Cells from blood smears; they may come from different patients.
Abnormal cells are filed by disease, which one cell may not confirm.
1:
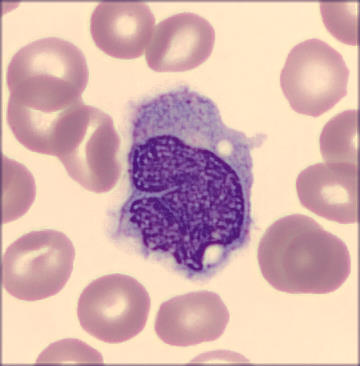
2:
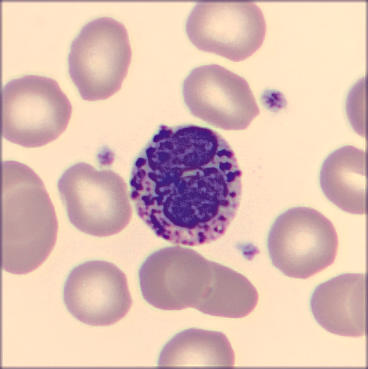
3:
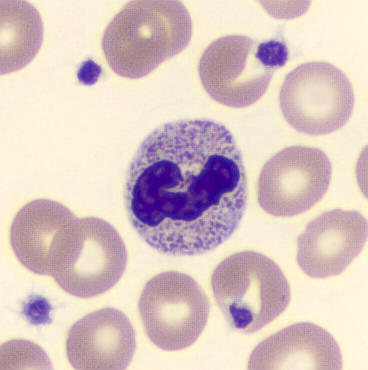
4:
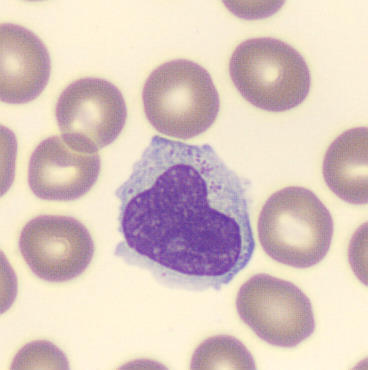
1: monocyte
2: basophil
3: neutrophil
4: large granular lymphocyte